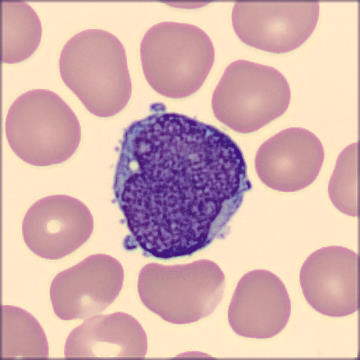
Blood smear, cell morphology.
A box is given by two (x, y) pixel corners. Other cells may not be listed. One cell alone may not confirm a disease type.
Undifferentiated blast: (110, 109)-(250, 261)